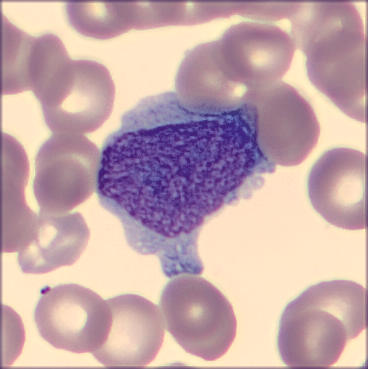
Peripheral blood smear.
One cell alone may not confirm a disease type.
This is a myeloblast.